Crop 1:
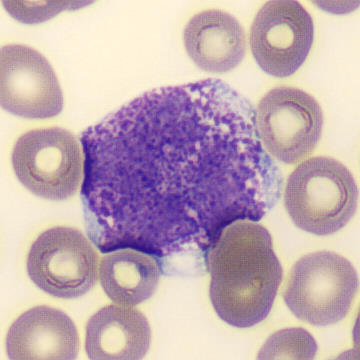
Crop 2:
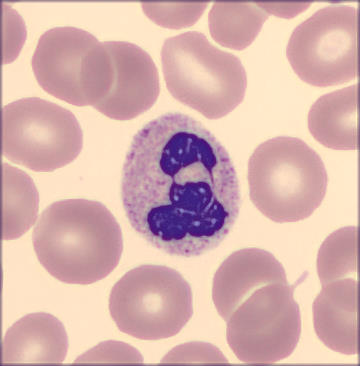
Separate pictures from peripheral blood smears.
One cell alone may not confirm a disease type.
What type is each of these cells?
Crop 1: acute promyelocytic leukemia (AML-M3) cell
Crop 2: neutrophil